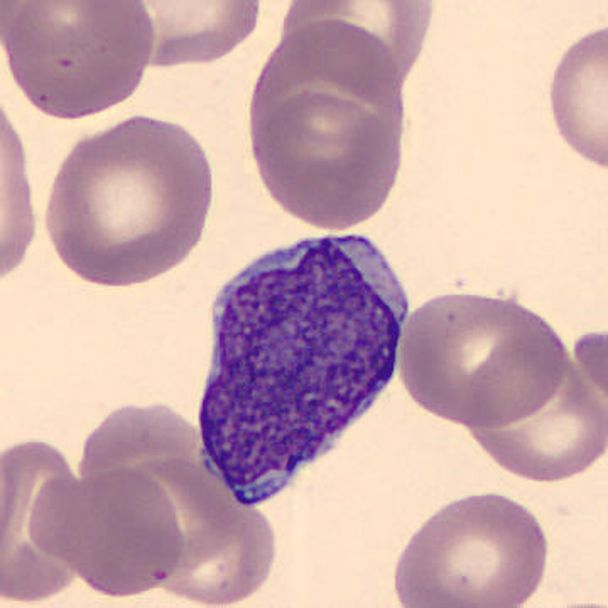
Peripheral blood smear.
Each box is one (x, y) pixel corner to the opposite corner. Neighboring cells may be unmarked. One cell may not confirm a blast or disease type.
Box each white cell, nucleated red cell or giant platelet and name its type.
Myeloblast: (197, 232) to (412, 502)